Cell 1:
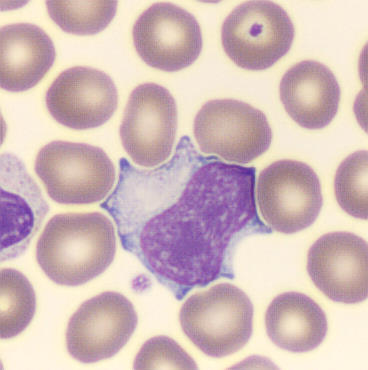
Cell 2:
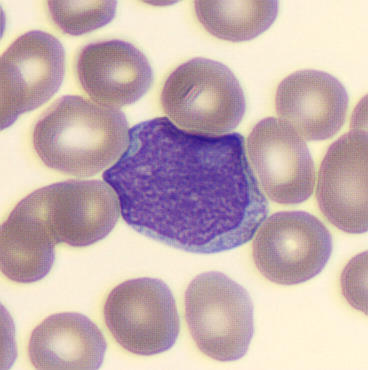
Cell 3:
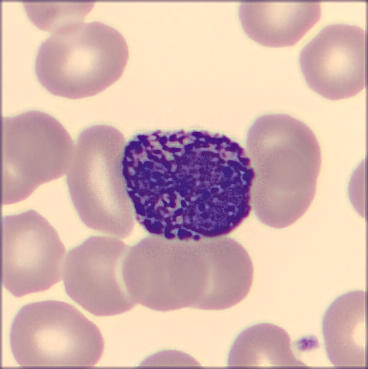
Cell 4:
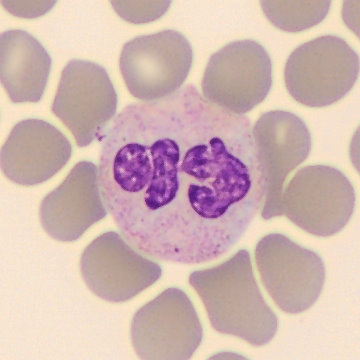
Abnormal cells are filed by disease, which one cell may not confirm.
Stained blood films; one typed cell per picture, not always from one patient.
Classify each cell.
Cell 1: hyperbasophilic/activated lymphocyte
Cell 2: undifferentiated blast
Cell 3: basophil
Cell 4: neutrophil